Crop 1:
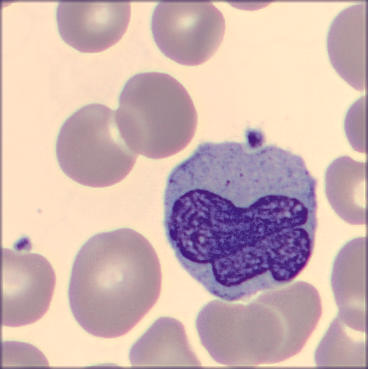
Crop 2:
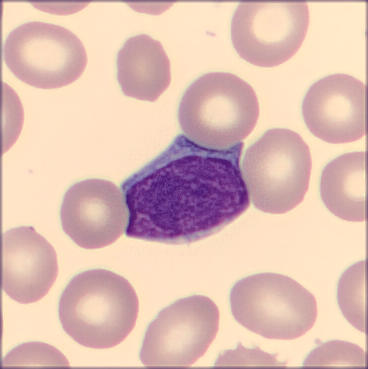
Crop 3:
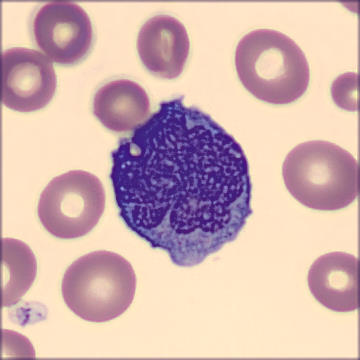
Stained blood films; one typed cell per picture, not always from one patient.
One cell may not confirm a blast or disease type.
Crop 1: monocyte
Crop 2: lymphocyte
Crop 3: acute promyelocytic leukemia (AML-M3) cell